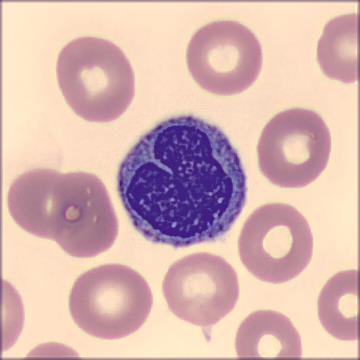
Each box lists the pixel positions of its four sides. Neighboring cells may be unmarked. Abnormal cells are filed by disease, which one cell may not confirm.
Peripheral blood smear.
Monocyte: left=116, top=113, right=250, bottom=250